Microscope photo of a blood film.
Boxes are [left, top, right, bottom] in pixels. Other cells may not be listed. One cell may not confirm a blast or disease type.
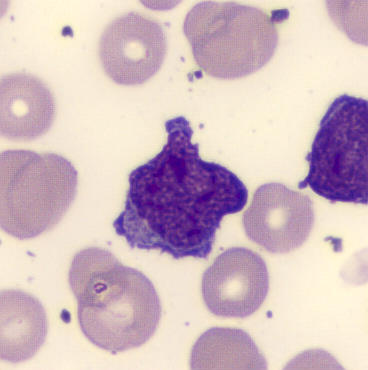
[112, 121, 248, 262]: lymphoblast